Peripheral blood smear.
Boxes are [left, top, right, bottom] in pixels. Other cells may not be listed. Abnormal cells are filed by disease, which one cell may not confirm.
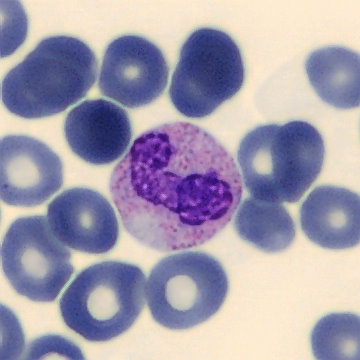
Neutrophil: [107, 120, 242, 253]